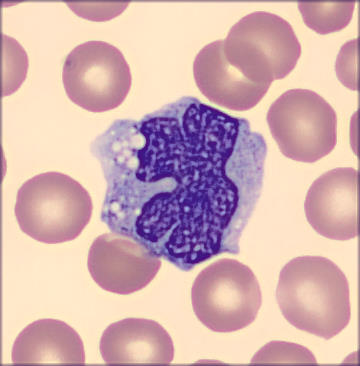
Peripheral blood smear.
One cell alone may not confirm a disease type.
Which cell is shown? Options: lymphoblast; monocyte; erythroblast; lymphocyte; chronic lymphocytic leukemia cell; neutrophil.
The cell is a monocyte.